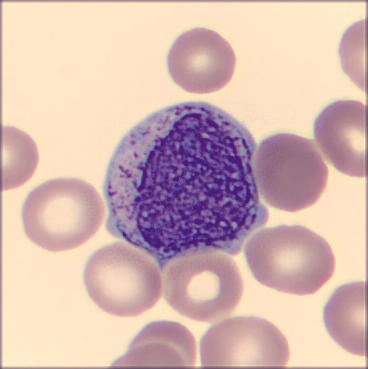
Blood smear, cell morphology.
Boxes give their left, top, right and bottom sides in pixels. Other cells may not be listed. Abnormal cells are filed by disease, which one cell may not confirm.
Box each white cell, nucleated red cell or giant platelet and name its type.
Myelocyte: left=102, top=99, right=264, bottom=267